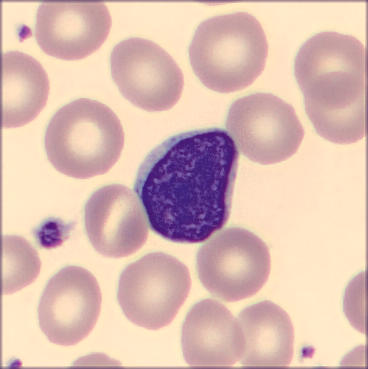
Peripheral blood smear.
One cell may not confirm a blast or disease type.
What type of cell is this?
The cell is a chronic lymphocytic leukemia cell.